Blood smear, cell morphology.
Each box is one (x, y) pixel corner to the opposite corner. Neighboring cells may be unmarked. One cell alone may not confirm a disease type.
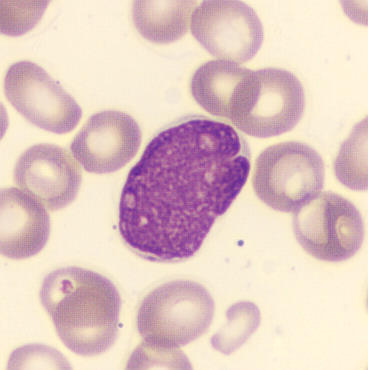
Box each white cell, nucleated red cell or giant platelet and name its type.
Lymphoblast: (114, 115) to (253, 265)